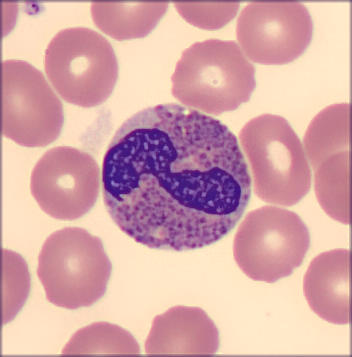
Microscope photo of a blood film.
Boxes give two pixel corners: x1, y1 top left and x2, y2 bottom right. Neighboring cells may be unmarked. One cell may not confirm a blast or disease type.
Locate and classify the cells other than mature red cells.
Eosinophil: x1=99 y1=100 x2=252 y2=251